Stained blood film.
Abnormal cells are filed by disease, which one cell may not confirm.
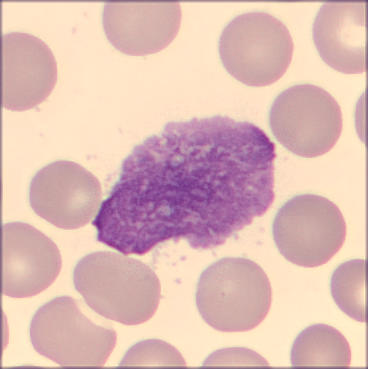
Lysed cell.